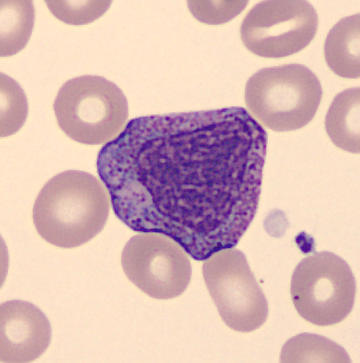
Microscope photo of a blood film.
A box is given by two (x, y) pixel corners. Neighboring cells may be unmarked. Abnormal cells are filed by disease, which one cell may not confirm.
Promyelocyte: (94, 104)-(269, 262)